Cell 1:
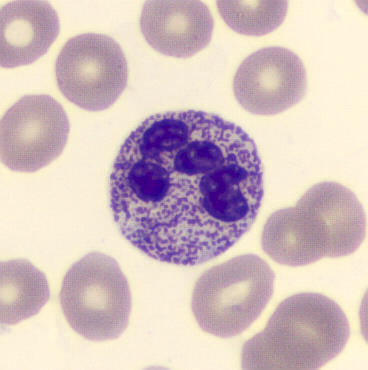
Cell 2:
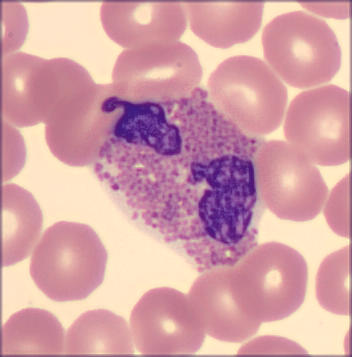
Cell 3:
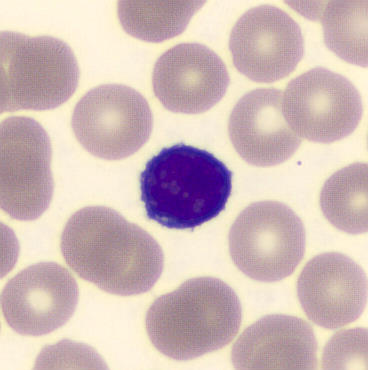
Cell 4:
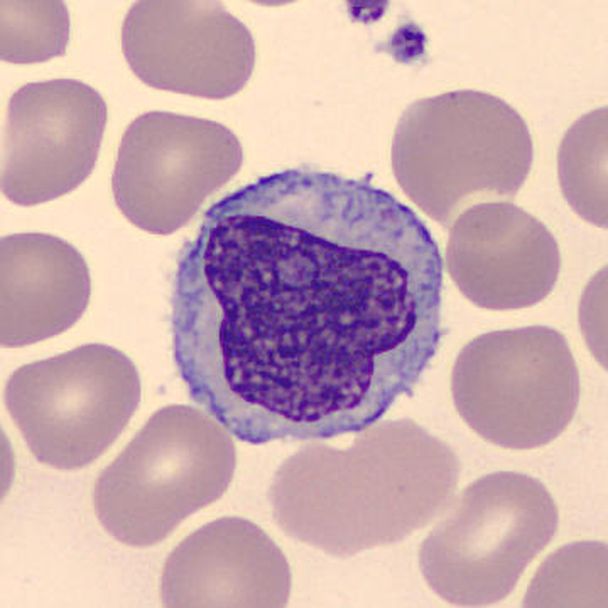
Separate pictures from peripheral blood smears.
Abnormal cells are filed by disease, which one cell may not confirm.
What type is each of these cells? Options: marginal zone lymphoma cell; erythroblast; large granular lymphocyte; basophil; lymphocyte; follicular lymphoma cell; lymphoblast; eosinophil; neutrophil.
Cell 1: neutrophil
Cell 2: eosinophil
Cell 3: lymphocyte
Cell 4: marginal zone lymphoma cell